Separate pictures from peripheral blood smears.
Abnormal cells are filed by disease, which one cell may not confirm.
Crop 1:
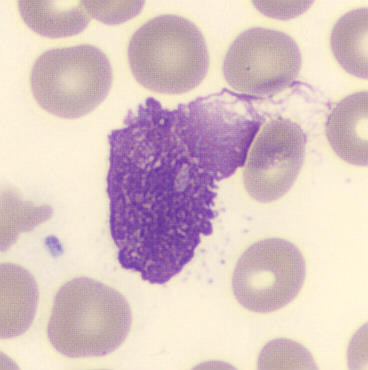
Lysed cell.
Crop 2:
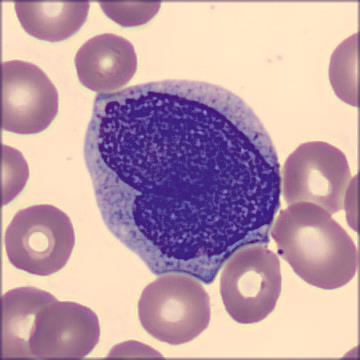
Acute promyelocytic leukemia (AML-M3) cell.